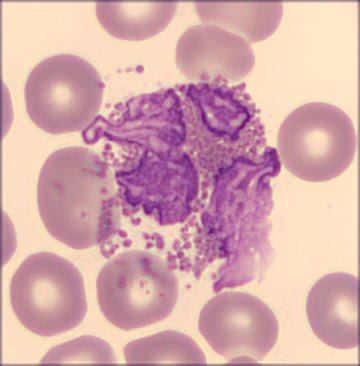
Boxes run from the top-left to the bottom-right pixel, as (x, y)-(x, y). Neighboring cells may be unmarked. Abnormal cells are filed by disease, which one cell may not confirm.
Peripheral blood smear.
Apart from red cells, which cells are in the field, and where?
Lysed cell: (98, 80)-(275, 291)